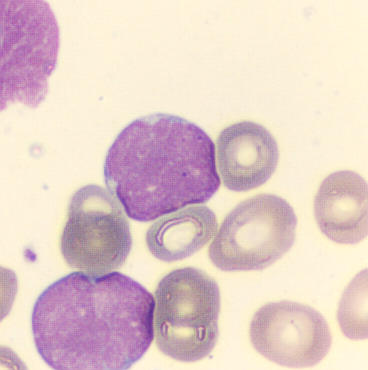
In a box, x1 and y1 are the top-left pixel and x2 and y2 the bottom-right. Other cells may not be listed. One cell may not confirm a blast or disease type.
Peripheral blood smear.
x1=30 y1=266 x2=160 y2=370: lymphoblast
x1=101 y1=108 x2=222 y2=223: lymphoblast